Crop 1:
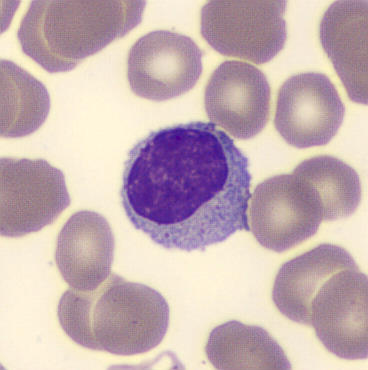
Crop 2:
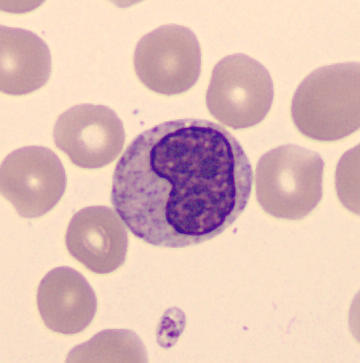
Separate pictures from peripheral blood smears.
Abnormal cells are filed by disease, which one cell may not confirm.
Crop 1: lymphocyte
Crop 2: metamyelocyte